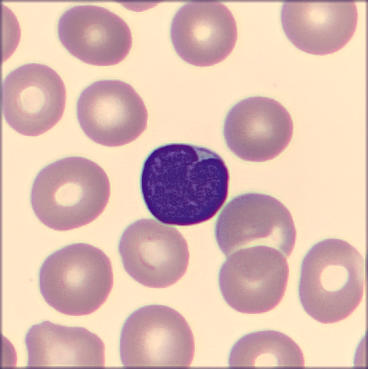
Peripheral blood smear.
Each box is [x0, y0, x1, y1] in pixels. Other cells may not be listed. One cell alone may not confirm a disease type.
Follicular lymphoma cell: [137, 140, 230, 225]